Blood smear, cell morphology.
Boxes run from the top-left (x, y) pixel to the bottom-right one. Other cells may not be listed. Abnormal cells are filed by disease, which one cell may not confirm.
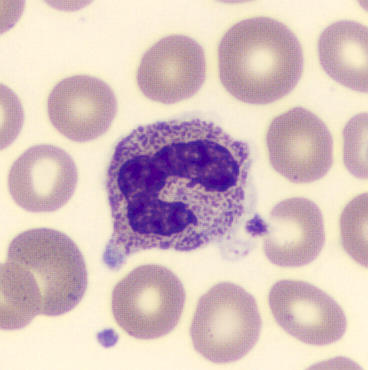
Neutrophil: (100, 114) to (256, 259)